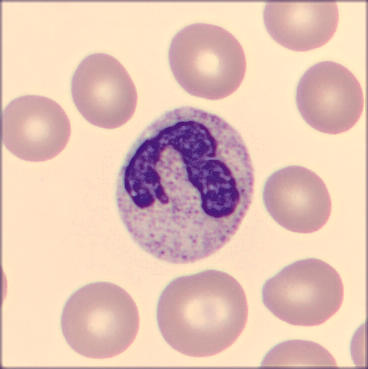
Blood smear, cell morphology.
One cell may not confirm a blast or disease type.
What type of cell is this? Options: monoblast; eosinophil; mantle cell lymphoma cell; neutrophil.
Neutrophil.